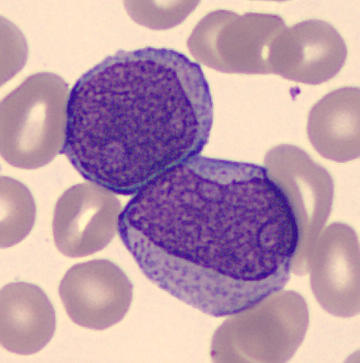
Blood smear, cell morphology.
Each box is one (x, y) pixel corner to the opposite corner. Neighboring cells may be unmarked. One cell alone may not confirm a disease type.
Monoblast: (60, 45) to (215, 195)
Monoblast: (117, 153) to (301, 318)